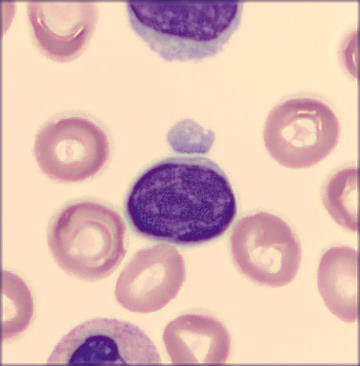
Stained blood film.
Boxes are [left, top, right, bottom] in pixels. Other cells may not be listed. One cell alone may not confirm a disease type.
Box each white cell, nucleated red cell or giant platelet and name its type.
Chronic lymphocytic leukemia cell: [122, 1, 248, 63]
Chronic lymphocytic leukemia cell: [125, 153, 238, 245]